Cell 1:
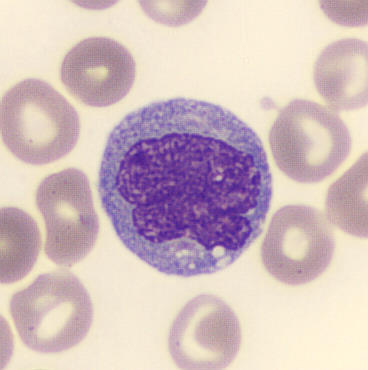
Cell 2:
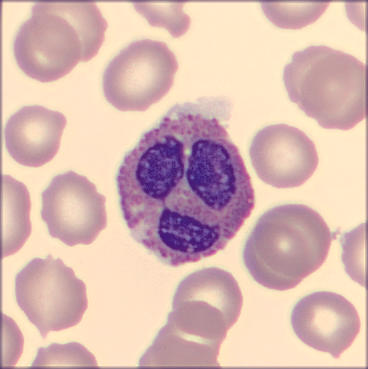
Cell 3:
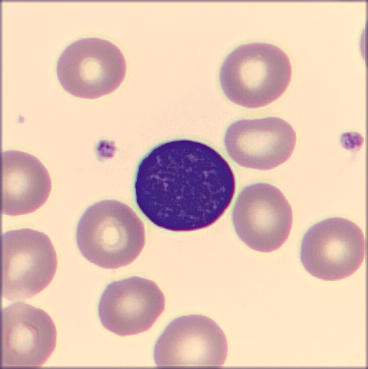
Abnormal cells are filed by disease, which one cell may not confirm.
Cells from blood smears; they may come from different patients.
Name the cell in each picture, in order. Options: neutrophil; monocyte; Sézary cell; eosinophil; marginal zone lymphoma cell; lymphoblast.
Cell 1: monocyte
Cell 2: eosinophil
Cell 3: lymphoblast